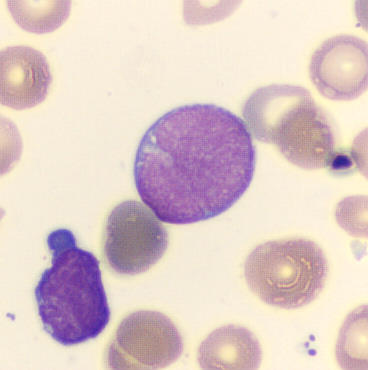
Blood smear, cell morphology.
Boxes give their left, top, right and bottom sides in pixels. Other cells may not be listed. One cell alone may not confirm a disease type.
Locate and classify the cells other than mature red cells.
Lymphocyte: left=17, top=226, right=94, bottom=351
Lymphoblast: left=130, top=99, right=259, bottom=226